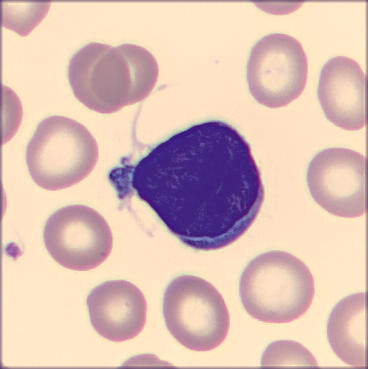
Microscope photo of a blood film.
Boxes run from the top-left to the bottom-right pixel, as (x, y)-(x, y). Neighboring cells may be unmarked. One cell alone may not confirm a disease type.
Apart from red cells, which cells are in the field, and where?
Sézary cell: (132, 117)-(264, 253)